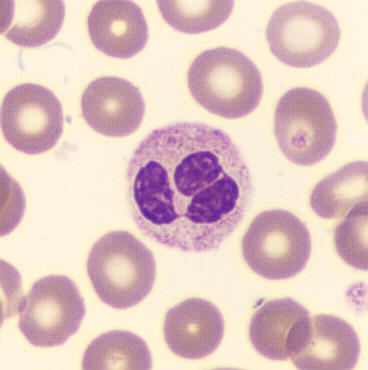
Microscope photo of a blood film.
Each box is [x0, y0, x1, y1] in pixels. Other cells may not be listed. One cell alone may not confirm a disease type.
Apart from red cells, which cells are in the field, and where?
Neutrophil: [125, 118, 255, 257]